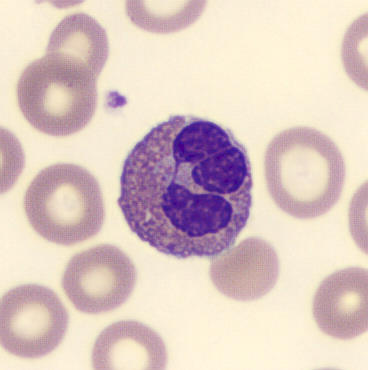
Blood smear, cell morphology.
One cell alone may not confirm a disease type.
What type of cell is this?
The cell is an eosinophil.